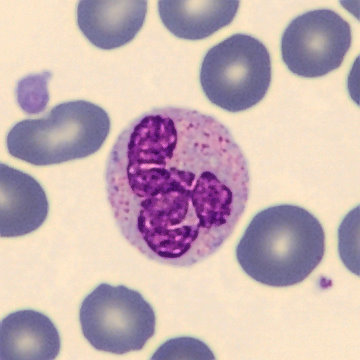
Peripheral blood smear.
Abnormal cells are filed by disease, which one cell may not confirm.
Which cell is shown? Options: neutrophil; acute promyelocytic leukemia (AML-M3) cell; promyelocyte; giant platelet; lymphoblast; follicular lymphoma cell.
Neutrophil.